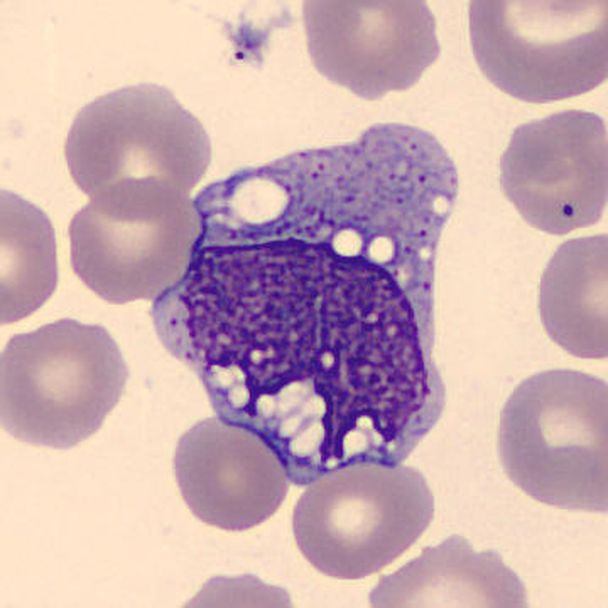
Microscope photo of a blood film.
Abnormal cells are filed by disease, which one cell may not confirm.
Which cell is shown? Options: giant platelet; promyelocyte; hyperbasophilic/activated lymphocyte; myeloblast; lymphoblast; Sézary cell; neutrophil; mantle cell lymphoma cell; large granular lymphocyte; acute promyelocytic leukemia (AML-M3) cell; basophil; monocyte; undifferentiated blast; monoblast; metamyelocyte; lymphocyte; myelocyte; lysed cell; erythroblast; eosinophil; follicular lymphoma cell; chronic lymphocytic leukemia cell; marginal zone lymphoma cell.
Monocyte.